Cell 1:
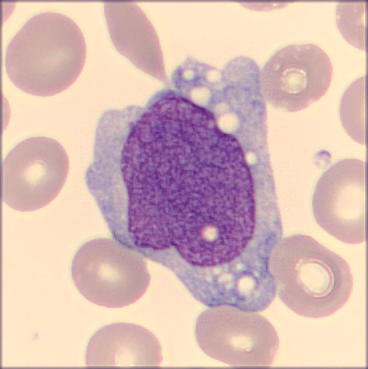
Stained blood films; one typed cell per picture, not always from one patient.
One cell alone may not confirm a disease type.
Monoblast.
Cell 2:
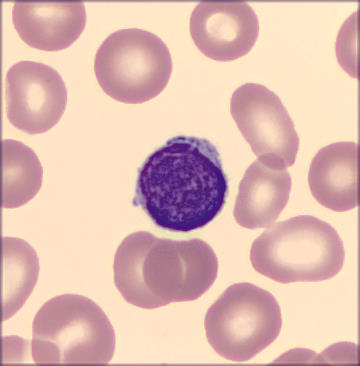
Chronic lymphocytic leukemia cell.
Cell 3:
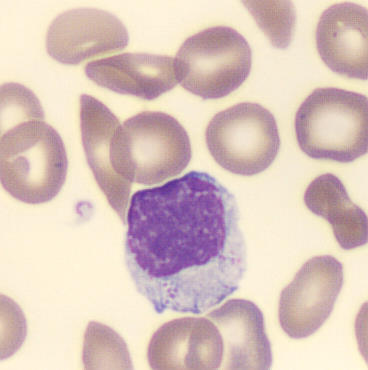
Large granular lymphocyte.